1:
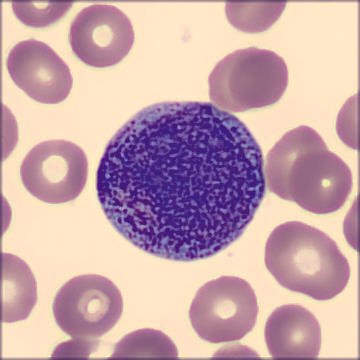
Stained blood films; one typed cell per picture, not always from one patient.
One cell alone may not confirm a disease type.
Acute promyelocytic leukemia (AML-M3) cell.
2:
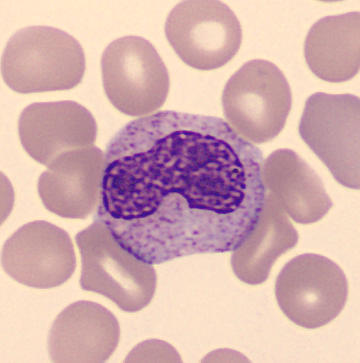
Metamyelocyte.
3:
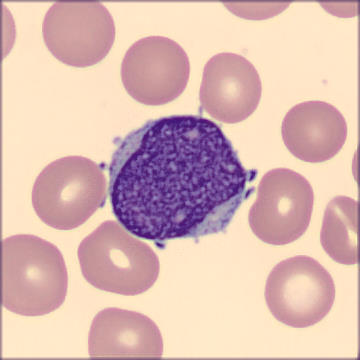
Undifferentiated blast.
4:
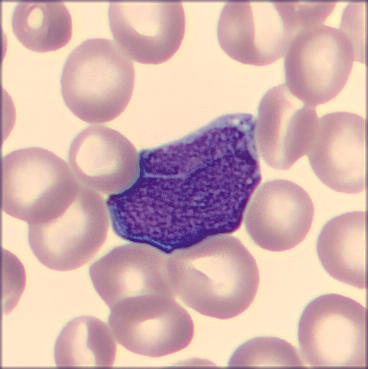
Lymphoblast.